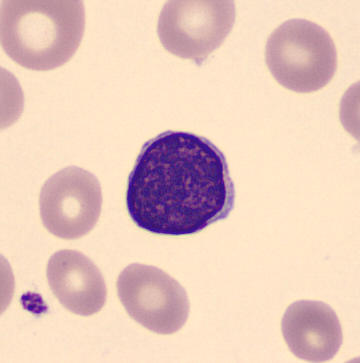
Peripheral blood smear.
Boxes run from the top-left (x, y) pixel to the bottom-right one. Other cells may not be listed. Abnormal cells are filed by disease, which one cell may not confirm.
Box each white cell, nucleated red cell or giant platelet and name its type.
Lymphocyte: (124, 129) to (235, 237)